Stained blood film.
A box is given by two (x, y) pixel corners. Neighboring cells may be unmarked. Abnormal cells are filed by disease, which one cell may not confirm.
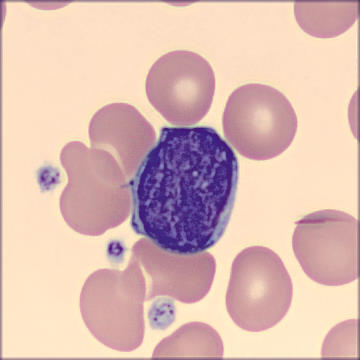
Chronic lymphocytic leukemia cell: (130, 123)-(241, 254)